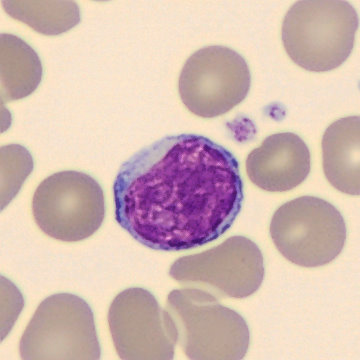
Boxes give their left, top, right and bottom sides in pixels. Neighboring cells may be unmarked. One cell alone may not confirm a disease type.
Blood smear, cell morphology.
Chronic lymphocytic leukemia cell: left=107, top=130, right=246, bottom=255